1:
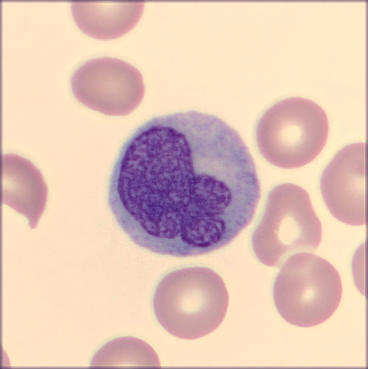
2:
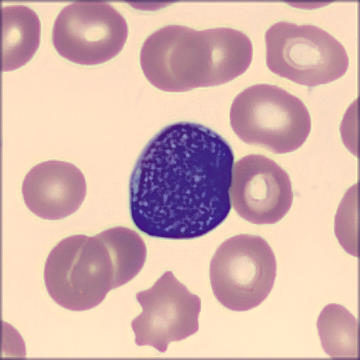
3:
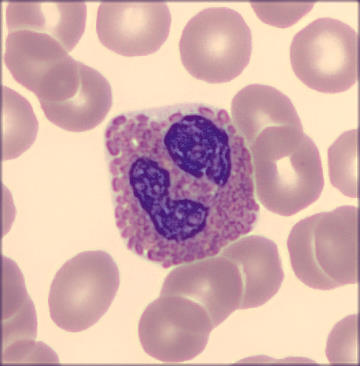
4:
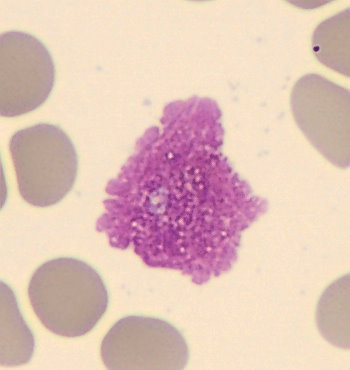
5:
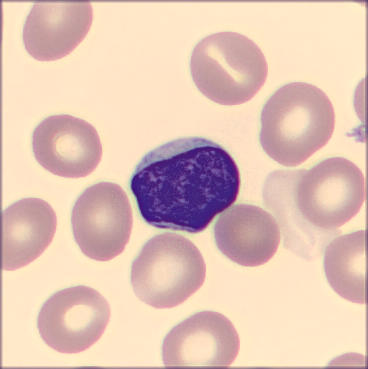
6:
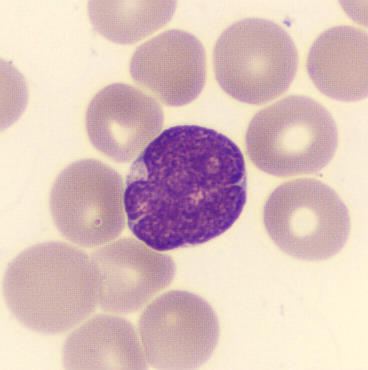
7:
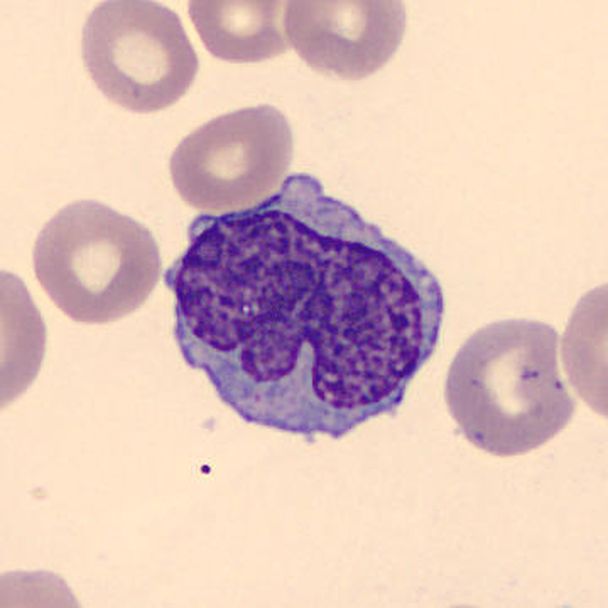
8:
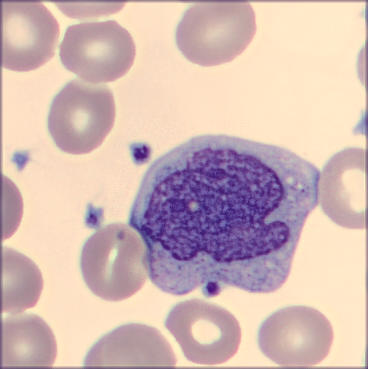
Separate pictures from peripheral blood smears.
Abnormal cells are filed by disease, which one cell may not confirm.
1: monocyte
2: undifferentiated blast
3: eosinophil
4: lysed cell
5: chronic lymphocytic leukemia cell
6: undifferentiated blast
7: monoblast
8: monocyte